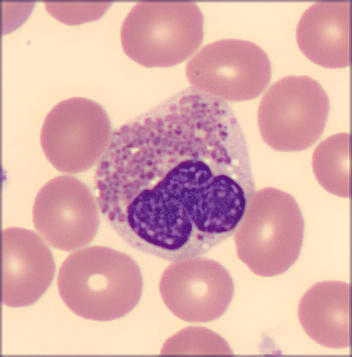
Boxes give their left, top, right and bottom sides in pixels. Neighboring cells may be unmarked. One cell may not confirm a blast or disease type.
Stained blood film.
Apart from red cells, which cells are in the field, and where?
Eosinophil: left=95, top=88, right=256, bottom=264